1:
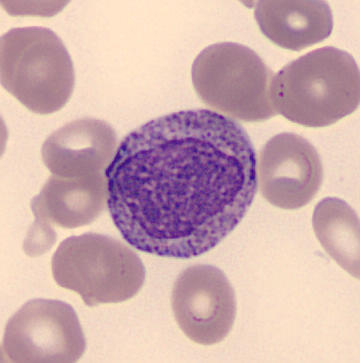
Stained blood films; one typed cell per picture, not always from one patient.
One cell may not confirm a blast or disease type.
Myelocyte.
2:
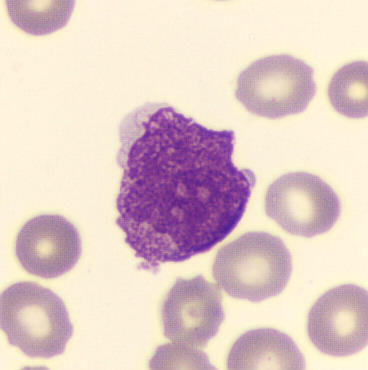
Acute promyelocytic leukemia (AML-M3) cell.
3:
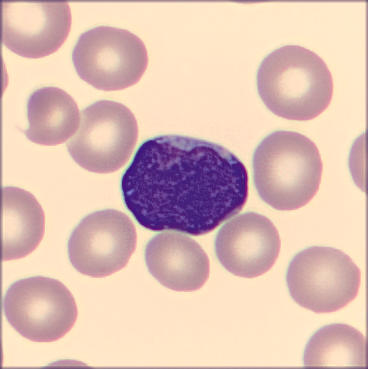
Lymphoblast.
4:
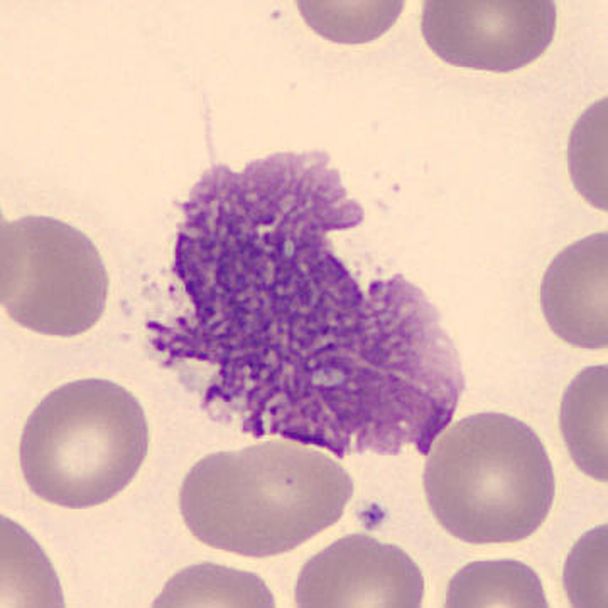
Lysed cell.